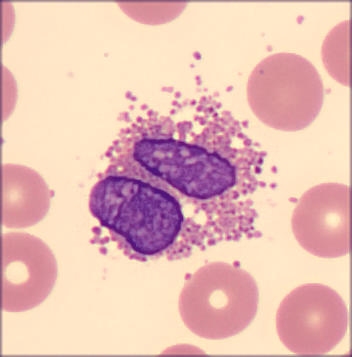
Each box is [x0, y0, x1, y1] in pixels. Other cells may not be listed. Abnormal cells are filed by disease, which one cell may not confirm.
Blood smear, cell morphology.
Eosinophil: [89, 97, 263, 264]